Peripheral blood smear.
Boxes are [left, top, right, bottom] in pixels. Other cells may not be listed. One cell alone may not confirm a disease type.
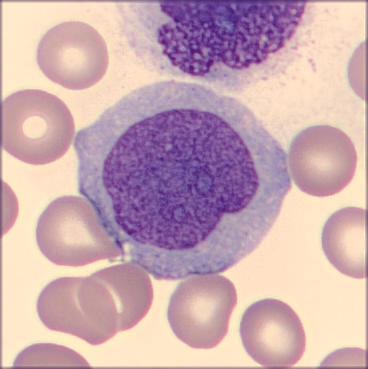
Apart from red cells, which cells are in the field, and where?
Monoblast: [72, 84, 292, 275]
Lysed cell: [139, 5, 299, 70]